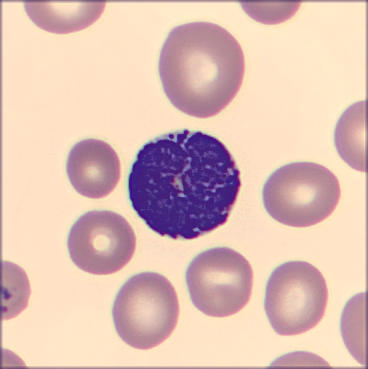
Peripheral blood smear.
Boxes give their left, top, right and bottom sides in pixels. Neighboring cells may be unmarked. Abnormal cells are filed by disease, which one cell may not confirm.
Basophil: left=126, top=126, right=241, bottom=240